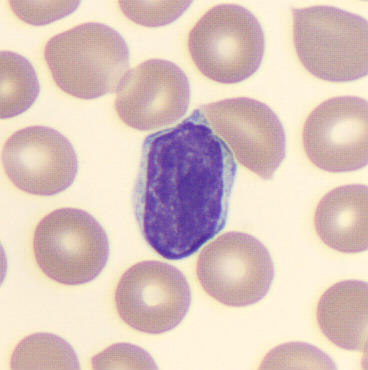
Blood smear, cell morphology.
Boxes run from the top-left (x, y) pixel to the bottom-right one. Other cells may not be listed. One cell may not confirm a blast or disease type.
(131, 105) to (237, 261): chronic lymphocytic leukemia cell